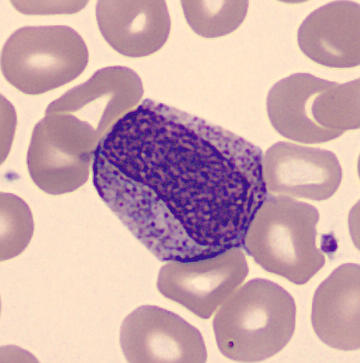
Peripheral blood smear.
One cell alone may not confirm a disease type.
Classified as a myelocyte.